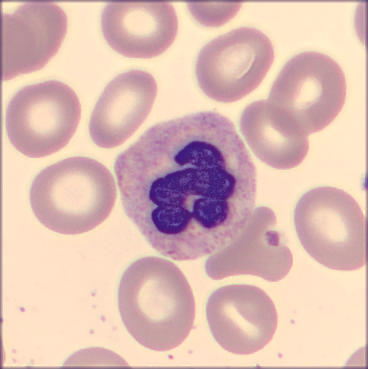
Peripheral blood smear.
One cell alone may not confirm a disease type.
Cell type: neutrophil.